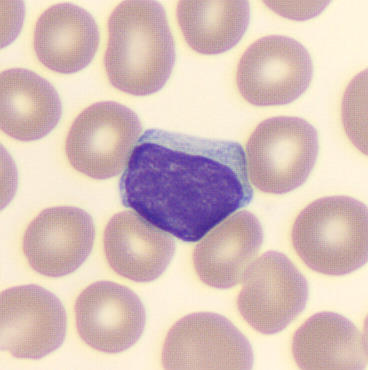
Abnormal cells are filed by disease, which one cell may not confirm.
Microscope photo of a blood film.
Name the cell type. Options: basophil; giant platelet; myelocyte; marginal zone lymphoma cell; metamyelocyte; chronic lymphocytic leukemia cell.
Chronic lymphocytic leukemia cell.